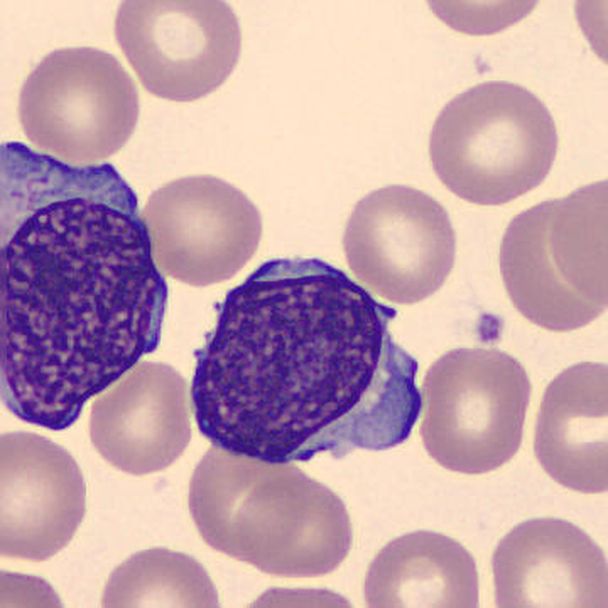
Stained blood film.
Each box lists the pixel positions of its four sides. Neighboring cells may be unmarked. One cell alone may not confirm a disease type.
Marginal zone lymphoma cell: left=0, top=139, right=169, bottom=429
Marginal zone lymphoma cell: left=186, top=254, right=419, bottom=466